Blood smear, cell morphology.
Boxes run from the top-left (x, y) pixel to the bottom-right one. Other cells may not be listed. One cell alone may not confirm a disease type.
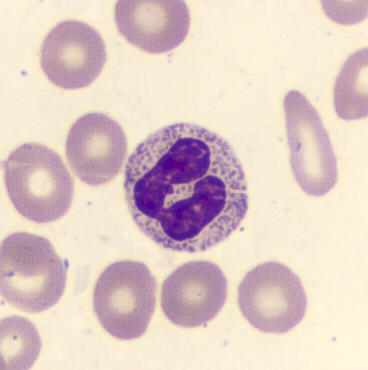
Neutrophil: (122, 119) to (251, 256)